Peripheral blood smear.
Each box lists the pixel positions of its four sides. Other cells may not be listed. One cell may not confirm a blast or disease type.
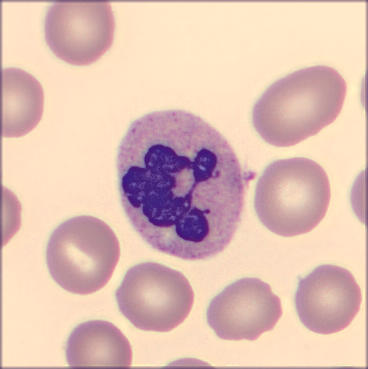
left=113, top=108, right=246, bottom=262: neutrophil